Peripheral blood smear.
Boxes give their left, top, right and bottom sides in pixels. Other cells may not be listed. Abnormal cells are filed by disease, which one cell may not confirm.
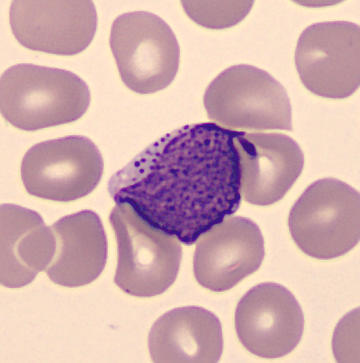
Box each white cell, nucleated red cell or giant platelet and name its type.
Myelocyte: left=106, top=122, right=250, bottom=245